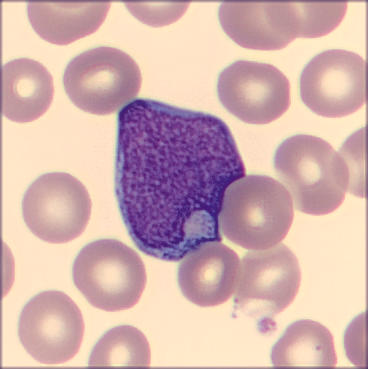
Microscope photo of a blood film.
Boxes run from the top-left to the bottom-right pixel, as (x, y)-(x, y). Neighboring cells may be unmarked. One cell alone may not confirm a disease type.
(110, 96)-(244, 262): myeloblast